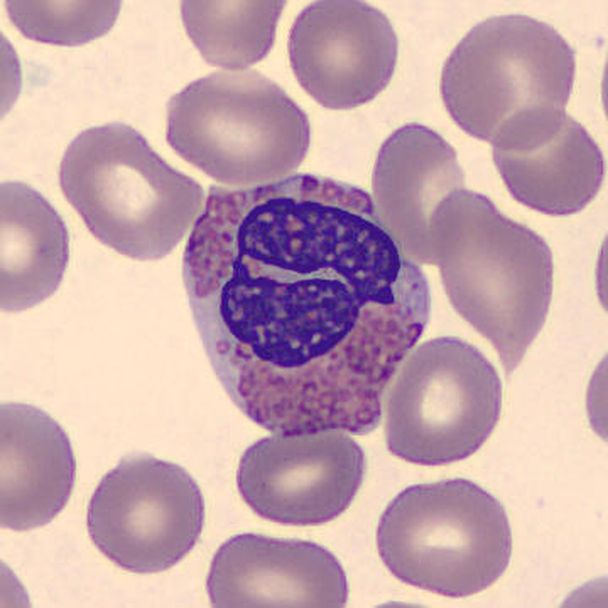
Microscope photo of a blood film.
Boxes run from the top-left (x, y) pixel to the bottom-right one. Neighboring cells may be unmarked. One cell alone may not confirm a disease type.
(181, 165) to (432, 436): eosinophil